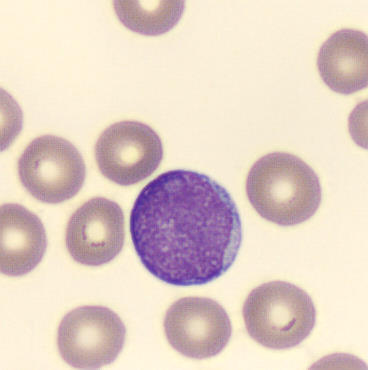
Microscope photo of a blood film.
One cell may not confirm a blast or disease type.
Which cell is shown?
Undifferentiated blast.